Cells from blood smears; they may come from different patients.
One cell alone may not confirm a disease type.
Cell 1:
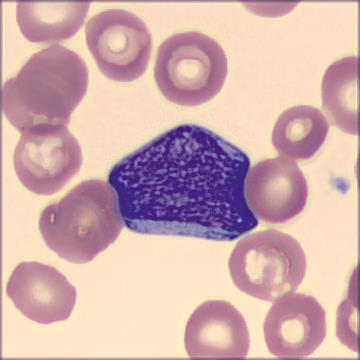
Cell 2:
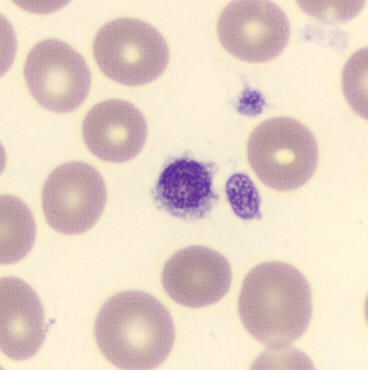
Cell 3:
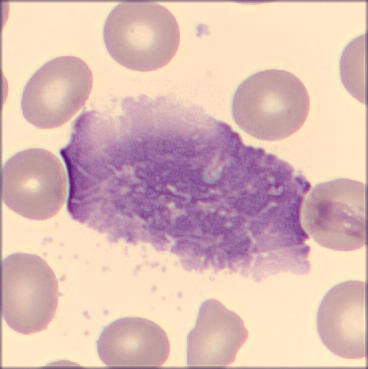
Cell 1: undifferentiated blast
Cell 2: giant platelet
Cell 3: lysed cell